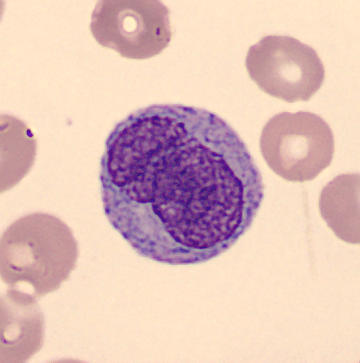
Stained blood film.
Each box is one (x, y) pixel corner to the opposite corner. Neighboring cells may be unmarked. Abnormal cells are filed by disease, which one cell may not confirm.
(94, 100) to (265, 267): monoblast